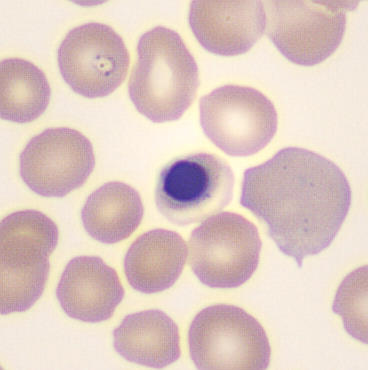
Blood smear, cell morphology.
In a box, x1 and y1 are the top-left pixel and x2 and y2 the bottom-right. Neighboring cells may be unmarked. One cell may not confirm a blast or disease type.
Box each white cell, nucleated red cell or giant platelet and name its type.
Erythroblast: x1=151 y1=150 x2=235 y2=227